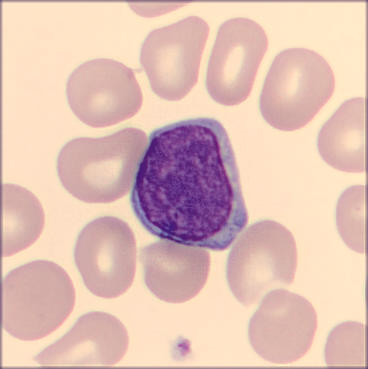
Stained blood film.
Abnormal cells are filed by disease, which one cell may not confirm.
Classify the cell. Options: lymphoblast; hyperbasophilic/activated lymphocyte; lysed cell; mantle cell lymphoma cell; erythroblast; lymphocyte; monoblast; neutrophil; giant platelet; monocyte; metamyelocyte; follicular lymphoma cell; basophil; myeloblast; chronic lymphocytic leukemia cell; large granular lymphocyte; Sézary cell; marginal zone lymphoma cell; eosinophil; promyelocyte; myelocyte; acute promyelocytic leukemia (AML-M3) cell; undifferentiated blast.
This is a lymphocyte.